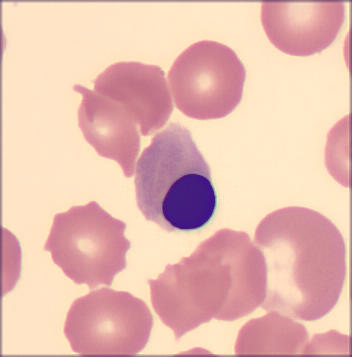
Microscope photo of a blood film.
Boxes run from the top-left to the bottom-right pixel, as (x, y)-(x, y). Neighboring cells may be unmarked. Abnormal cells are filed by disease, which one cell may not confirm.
Erythroblast: (133, 125)-(217, 231)